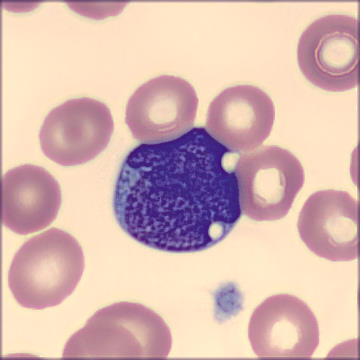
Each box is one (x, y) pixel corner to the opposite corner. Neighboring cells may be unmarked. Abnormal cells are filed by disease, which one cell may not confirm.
Peripheral blood smear.
Undifferentiated blast: (111, 125) to (242, 254)